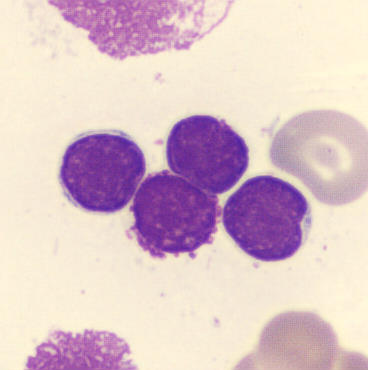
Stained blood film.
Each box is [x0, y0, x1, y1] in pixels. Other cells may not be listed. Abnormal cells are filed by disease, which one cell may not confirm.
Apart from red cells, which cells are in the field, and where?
Lysed cell: [49, 0, 202, 72]
Follicular lymphoma cell: [56, 126, 146, 214]
Follicular lymphoma cell: [128, 169, 219, 260]
Follicular lymphoma cell: [164, 111, 249, 194]
Follicular lymphoma cell: [222, 173, 311, 262]
5 cells are marked: follicular lymphoma cell (4) and lysed cell (1).